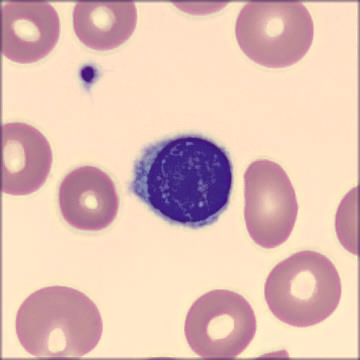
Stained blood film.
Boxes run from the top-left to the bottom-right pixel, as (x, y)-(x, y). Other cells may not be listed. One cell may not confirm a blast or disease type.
Chronic lymphocytic leukemia cell: (131, 130)-(235, 230)